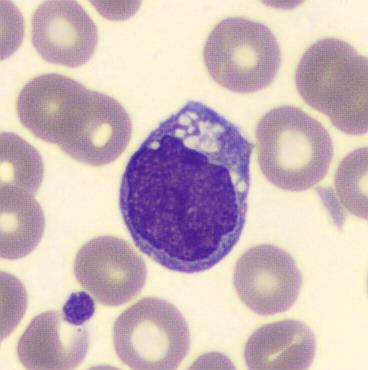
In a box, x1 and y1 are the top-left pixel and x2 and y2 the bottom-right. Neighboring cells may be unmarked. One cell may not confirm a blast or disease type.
Stained blood film.
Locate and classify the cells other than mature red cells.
Monocyte: x1=115 y1=100 x2=258 y2=276